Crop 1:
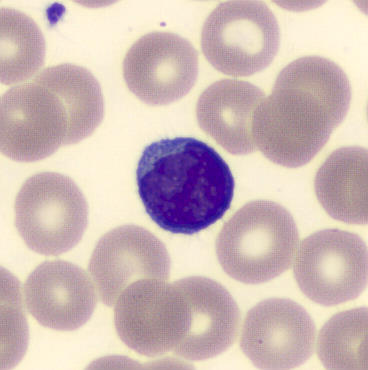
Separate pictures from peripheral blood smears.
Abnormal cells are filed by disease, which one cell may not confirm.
Lymphocyte.
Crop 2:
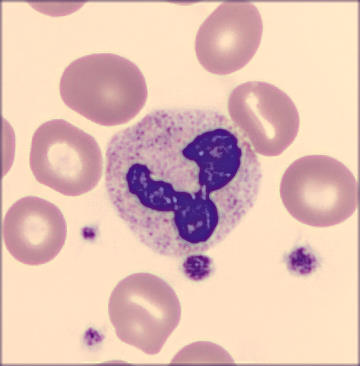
Neutrophil.
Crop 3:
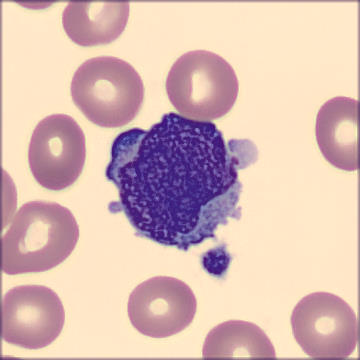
Acute promyelocytic leukemia (AML-M3) cell.